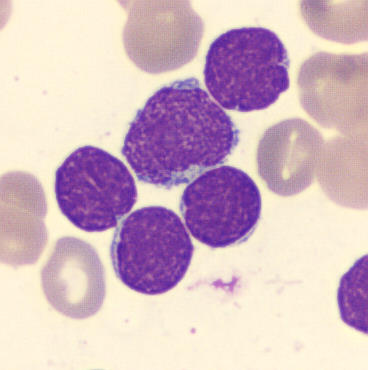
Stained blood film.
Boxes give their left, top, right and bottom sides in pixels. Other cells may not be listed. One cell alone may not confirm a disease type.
5 cells are marked: follicular lymphoma cell (5).
Follicular lymphoma cell: left=51, top=143, right=137, bottom=232
Follicular lymphoma cell: left=109, top=203, right=196, bottom=294
Follicular lymphoma cell: left=121, top=77, right=239, bottom=191
Follicular lymphoma cell: left=178, top=165, right=263, bottom=248
Follicular lymphoma cell: left=202, top=24, right=292, bottom=112